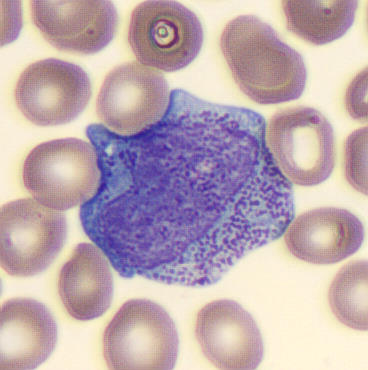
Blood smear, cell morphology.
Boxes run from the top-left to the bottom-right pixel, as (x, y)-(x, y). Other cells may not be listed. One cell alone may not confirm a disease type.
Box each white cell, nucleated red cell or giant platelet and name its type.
Promyelocyte: (79, 85)-(294, 292)